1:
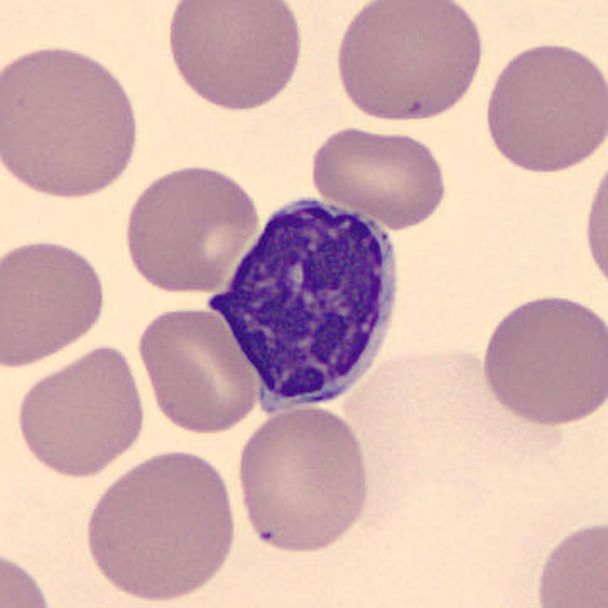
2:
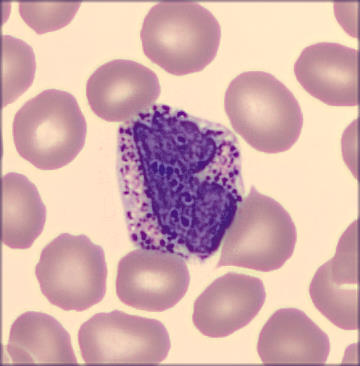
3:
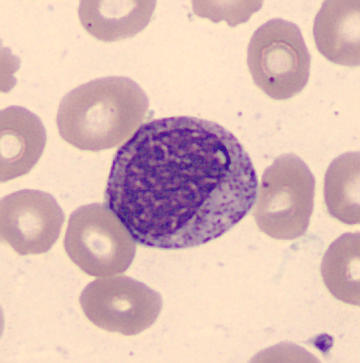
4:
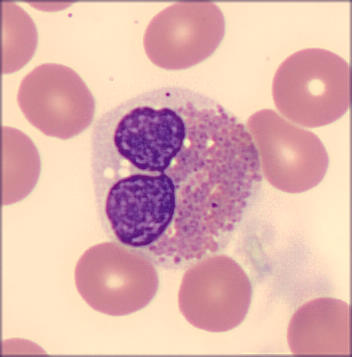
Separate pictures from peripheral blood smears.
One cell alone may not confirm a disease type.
1: chronic lymphocytic leukemia cell
2: basophil
3: myelocyte
4: eosinophil